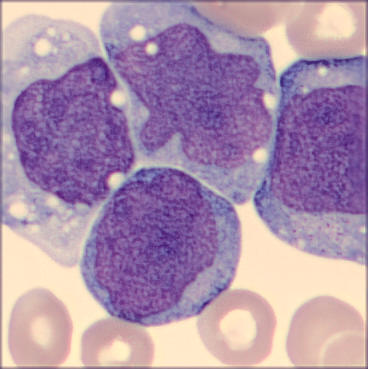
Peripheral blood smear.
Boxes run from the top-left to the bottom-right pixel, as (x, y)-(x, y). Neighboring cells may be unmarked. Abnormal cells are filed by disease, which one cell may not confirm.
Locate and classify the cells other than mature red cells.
Monoblast: (2, 10)-(135, 275)
Monoblast: (80, 163)-(240, 328)
Monoblast: (97, 0)-(279, 207)
Monoblast: (252, 48)-(366, 270)
4 cells are marked: monoblast (4).